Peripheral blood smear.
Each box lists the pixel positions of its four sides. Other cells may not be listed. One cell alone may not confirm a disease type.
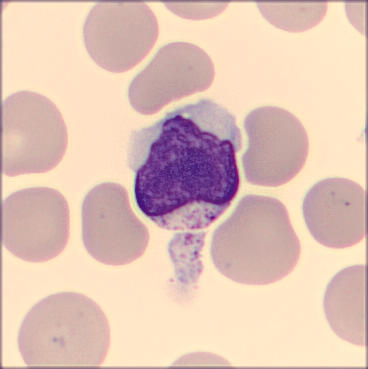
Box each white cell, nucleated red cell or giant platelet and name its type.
Large granular lymphocyte: left=129, top=98, right=242, bottom=233